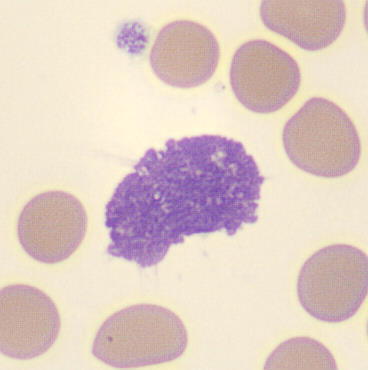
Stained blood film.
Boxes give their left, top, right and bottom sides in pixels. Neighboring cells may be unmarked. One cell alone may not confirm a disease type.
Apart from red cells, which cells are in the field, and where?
Lysed cell: left=99, top=129, right=266, bottom=270